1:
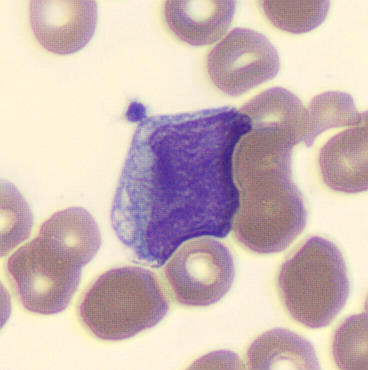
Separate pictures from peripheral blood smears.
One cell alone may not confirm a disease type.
Myeloblast.
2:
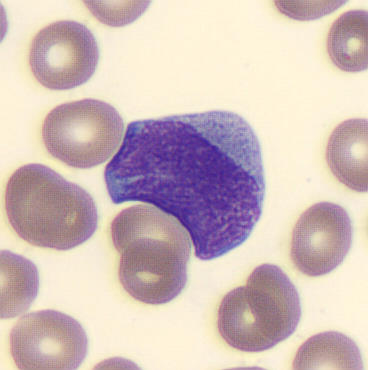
Myeloblast.
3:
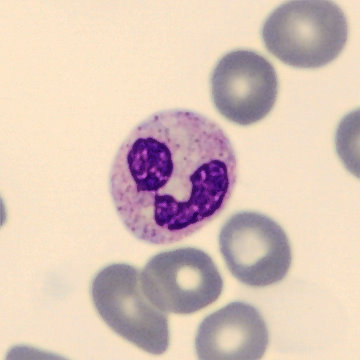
Neutrophil.
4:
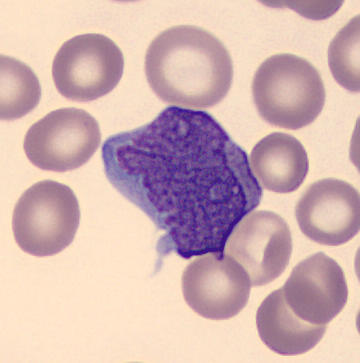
Acute promyelocytic leukemia (AML-M3) cell.
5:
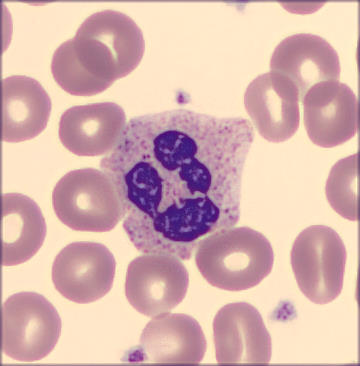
Neutrophil.
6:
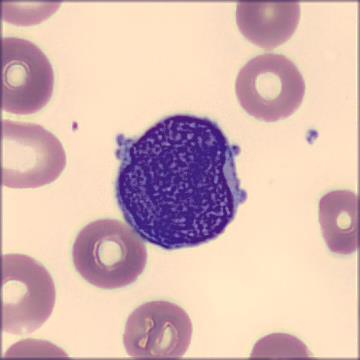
Undifferentiated blast.
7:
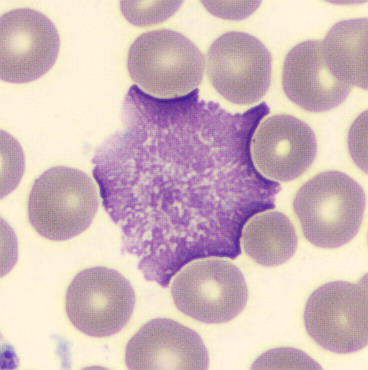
Lysed cell.
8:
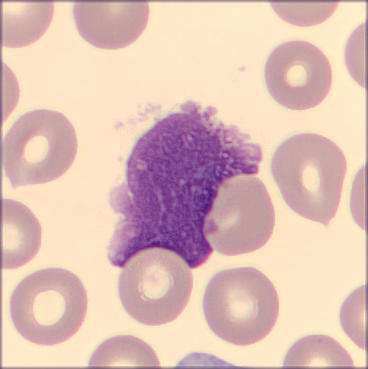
Lysed cell.